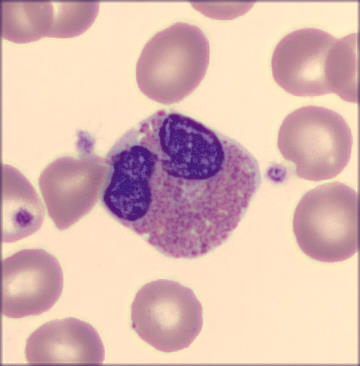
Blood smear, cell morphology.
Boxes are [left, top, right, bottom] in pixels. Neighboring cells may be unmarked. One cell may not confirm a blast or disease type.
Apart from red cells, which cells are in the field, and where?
Eosinophil: [98, 108, 257, 260]